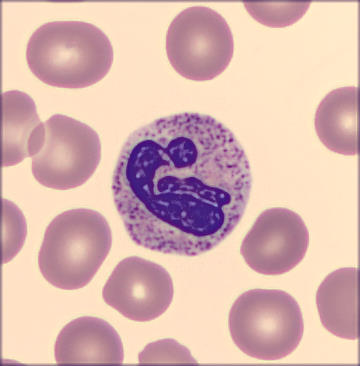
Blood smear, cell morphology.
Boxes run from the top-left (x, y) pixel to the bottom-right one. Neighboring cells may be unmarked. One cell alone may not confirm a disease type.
(110, 110) to (253, 260): neutrophil